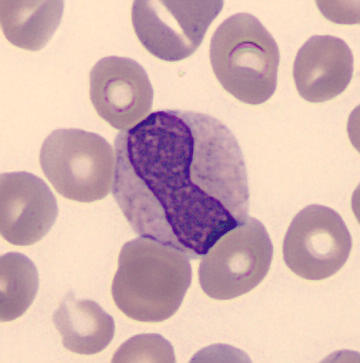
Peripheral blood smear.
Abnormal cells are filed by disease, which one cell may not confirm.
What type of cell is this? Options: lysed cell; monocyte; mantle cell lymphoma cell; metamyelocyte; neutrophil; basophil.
Metamyelocyte.